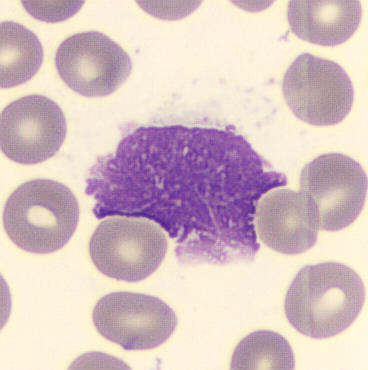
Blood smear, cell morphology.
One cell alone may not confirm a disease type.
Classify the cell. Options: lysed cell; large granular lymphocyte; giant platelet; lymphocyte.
This is a lysed cell.